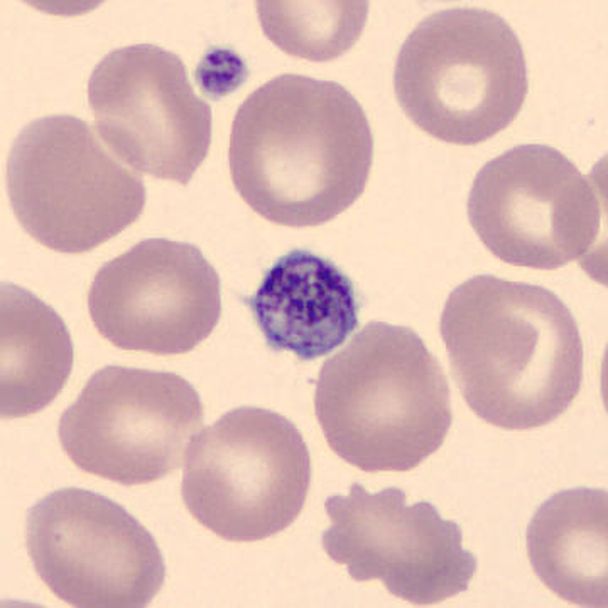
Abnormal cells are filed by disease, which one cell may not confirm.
Blood smear, cell morphology.
Cell type: giant platelet.